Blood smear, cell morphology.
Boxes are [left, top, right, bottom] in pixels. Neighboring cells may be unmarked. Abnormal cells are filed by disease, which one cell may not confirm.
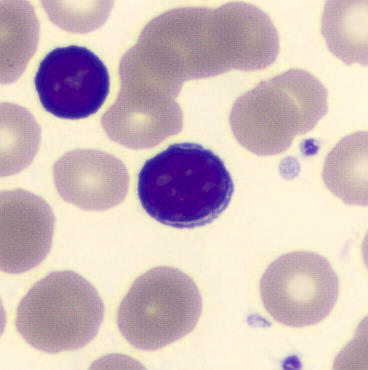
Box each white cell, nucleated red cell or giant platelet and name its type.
Chronic lymphocytic leukemia cell: [33, 43, 112, 121]
Chronic lymphocytic leukemia cell: [135, 138, 234, 230]